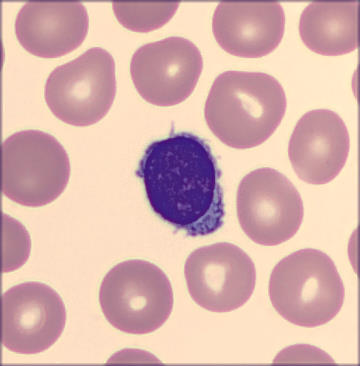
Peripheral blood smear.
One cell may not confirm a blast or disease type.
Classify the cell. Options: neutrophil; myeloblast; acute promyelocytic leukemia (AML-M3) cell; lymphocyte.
Lymphocyte.